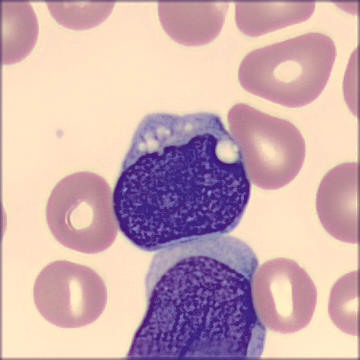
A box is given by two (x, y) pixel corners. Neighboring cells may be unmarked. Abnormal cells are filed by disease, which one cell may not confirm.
Peripheral blood smear.
Undifferentiated blast: (109, 111)-(252, 254)
Undifferentiated blast: (112, 242)-(275, 339)